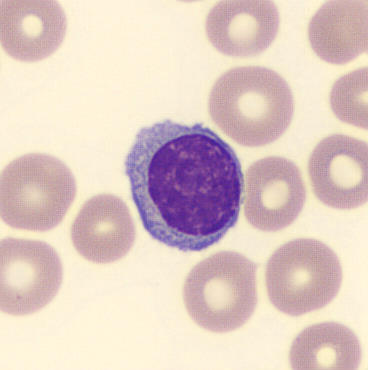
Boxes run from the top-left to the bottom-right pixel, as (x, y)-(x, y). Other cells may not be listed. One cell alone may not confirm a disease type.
Peripheral blood smear.
Lymphocyte: (124, 119)-(245, 253)